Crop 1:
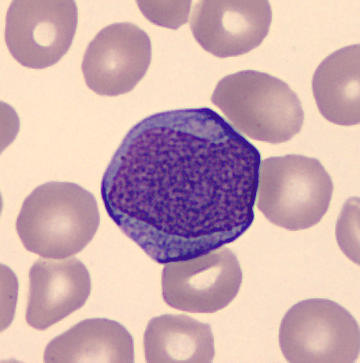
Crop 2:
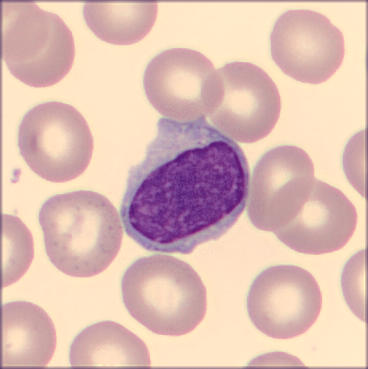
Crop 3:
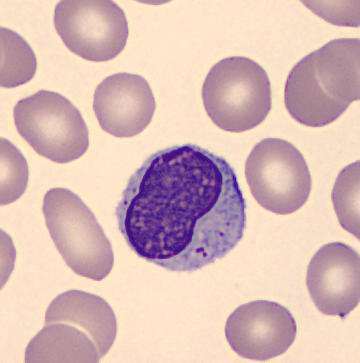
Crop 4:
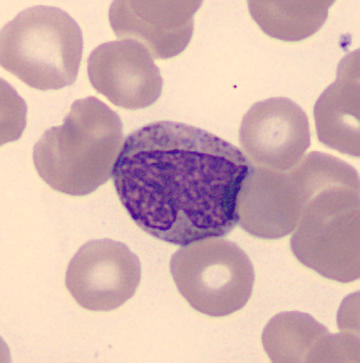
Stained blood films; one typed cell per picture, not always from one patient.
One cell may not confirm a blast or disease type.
Crop 1: myeloblast
Crop 2: lymphocyte
Crop 3: large granular lymphocyte
Crop 4: metamyelocyte